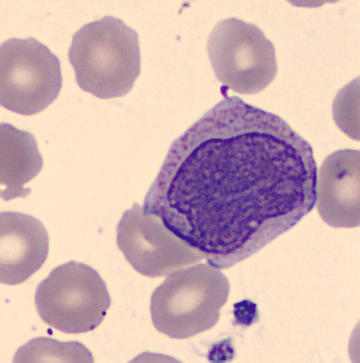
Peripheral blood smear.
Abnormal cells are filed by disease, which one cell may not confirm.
Acute promyelocytic leukemia (AML-M3) cell.